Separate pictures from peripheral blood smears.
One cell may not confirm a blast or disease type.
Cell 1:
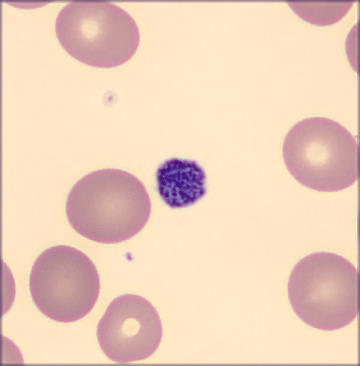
Giant platelet.
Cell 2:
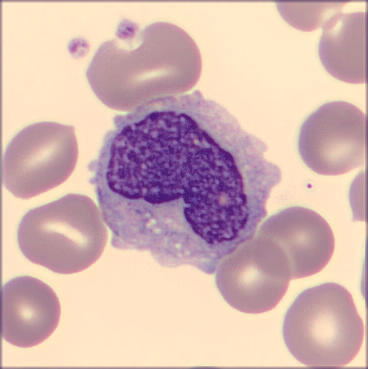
Monocyte.
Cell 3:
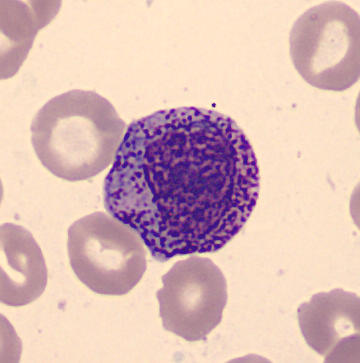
Promyelocyte.
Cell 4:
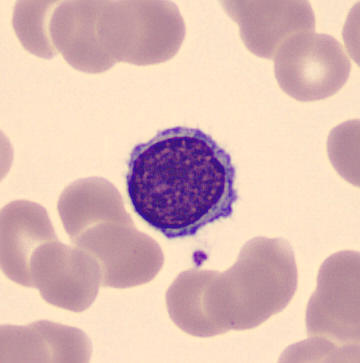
Marginal zone lymphoma cell.
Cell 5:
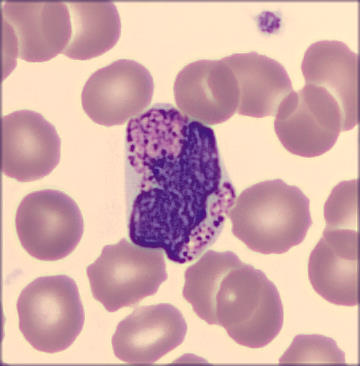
Basophil.
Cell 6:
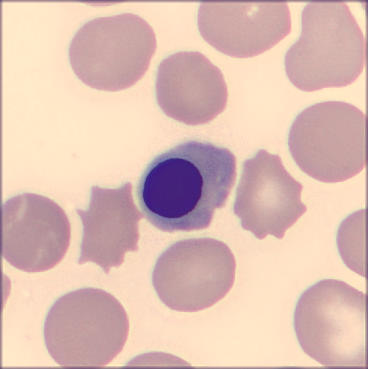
Erythroblast.